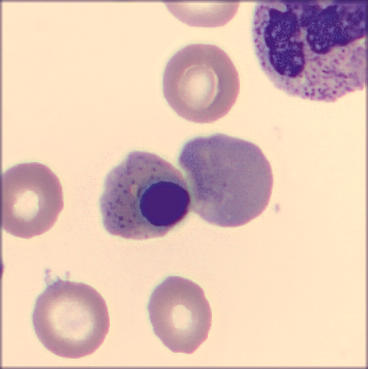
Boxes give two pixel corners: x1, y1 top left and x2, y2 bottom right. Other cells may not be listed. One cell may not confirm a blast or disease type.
Blood smear, cell morphology.
Erythroblast: x1=98 y1=149 x2=190 y2=240